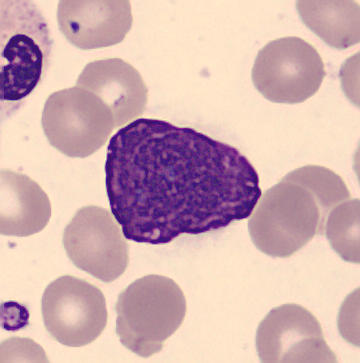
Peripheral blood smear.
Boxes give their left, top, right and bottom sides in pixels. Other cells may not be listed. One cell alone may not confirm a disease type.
Follicular lymphoma cell: left=102, top=111, right=261, bottom=249